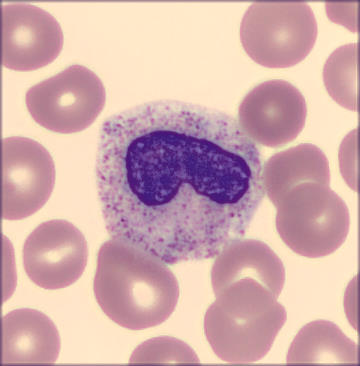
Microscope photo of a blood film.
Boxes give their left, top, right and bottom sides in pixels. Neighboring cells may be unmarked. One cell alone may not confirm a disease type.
left=94, top=96, right=264, bottom=264: neutrophil